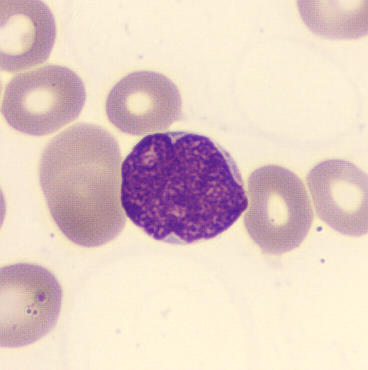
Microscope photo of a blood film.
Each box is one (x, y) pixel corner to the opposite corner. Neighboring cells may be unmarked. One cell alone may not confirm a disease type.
(121, 128) to (247, 247): myeloblast